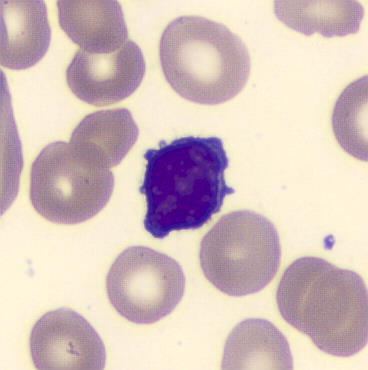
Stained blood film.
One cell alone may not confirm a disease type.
The cell is a lymphocyte.